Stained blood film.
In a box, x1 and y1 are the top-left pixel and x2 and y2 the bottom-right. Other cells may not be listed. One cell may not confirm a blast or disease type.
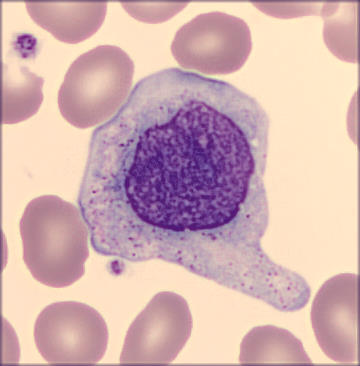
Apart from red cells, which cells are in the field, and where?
Monocyte: x1=77 y1=61 x2=272 y2=278